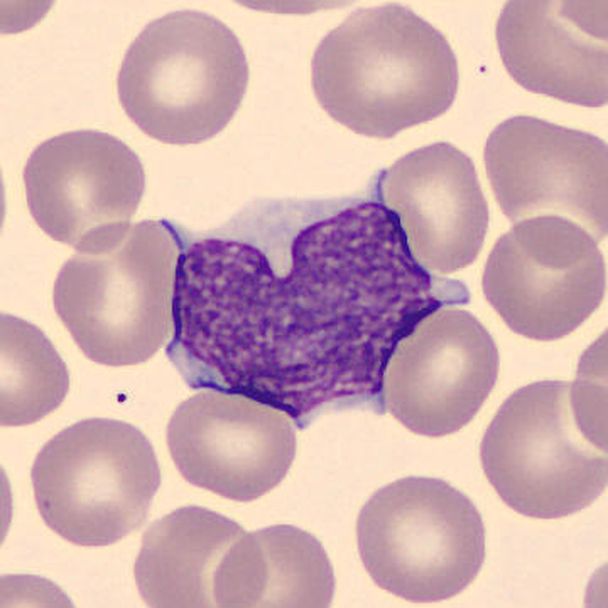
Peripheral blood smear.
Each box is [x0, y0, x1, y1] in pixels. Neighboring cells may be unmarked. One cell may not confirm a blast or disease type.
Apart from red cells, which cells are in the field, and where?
Monocyte: [164, 191, 433, 429]